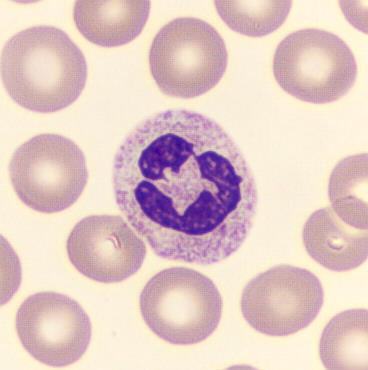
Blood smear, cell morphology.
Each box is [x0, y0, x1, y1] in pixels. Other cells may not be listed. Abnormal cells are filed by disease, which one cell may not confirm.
[111, 107, 259, 267]: neutrophil